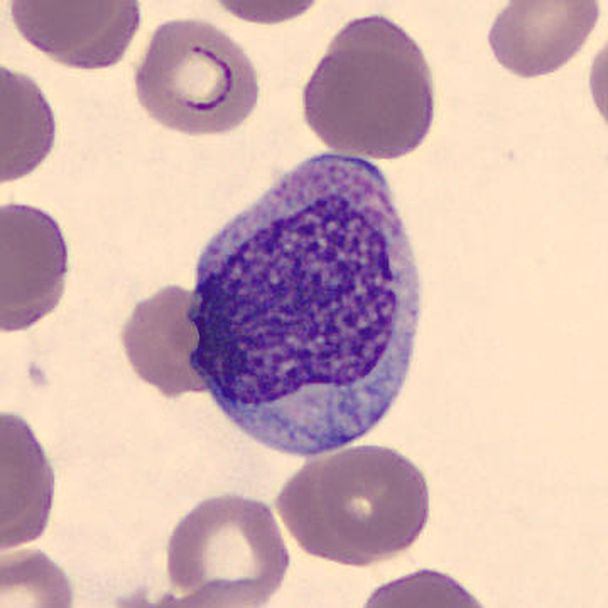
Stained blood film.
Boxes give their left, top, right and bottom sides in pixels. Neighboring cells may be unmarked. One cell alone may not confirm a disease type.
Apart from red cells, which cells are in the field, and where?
Myelocyte: left=179, top=147, right=426, bottom=461